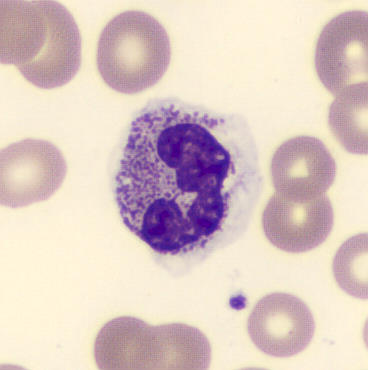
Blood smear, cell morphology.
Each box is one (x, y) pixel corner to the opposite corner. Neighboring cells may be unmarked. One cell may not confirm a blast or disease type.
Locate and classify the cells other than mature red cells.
Neutrophil: (107, 98) to (261, 277)